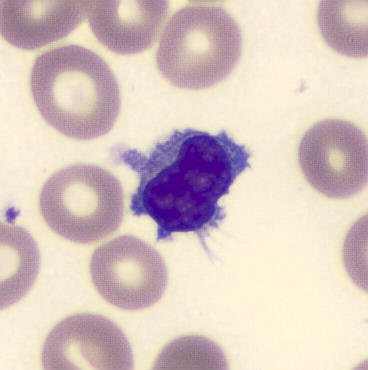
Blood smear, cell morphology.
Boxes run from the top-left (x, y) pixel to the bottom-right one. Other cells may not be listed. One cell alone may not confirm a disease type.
Lymphocyte: (121, 124) to (251, 241)